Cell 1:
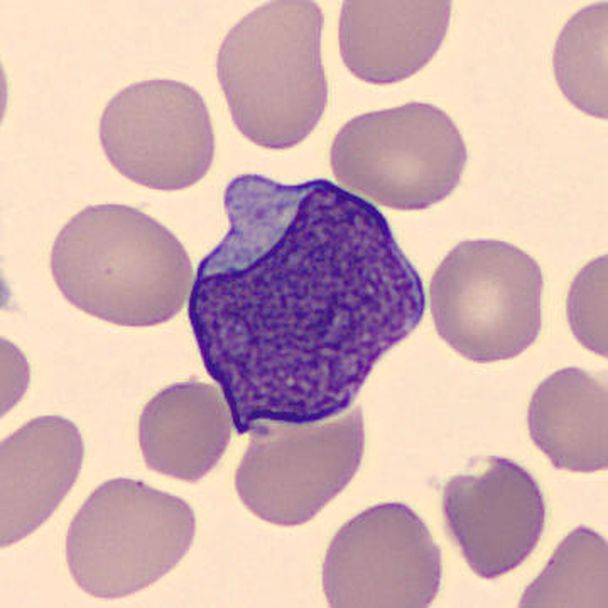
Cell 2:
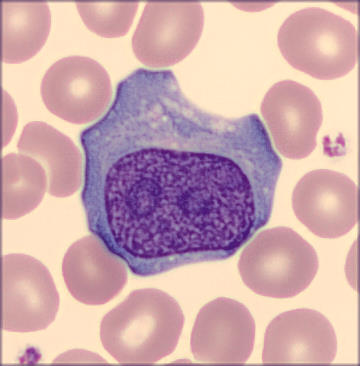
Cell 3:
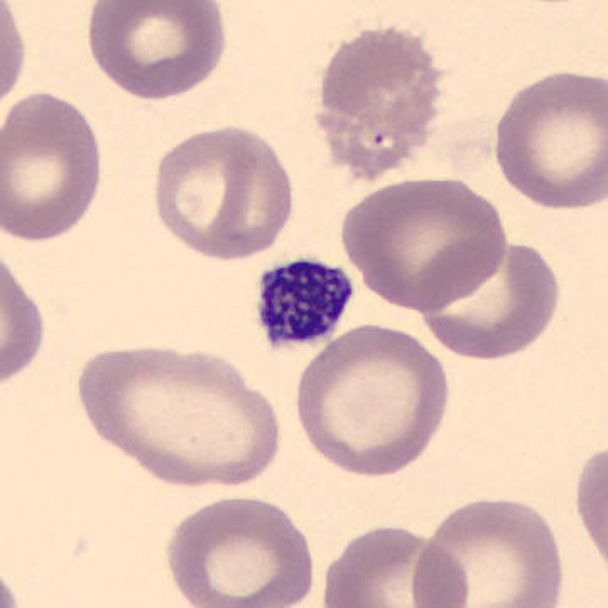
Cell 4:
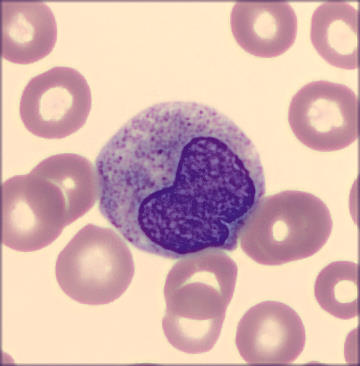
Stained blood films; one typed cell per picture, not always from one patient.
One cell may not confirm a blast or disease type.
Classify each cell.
Cell 1: myeloblast
Cell 2: hyperbasophilic/activated lymphocyte
Cell 3: giant platelet
Cell 4: metamyelocyte